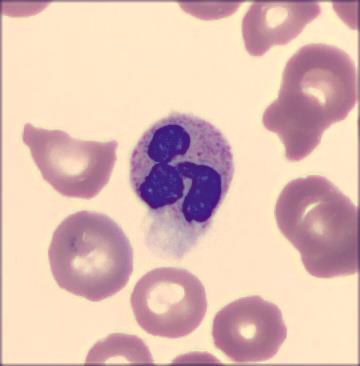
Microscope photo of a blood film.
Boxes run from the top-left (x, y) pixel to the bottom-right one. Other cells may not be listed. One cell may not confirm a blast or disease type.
Neutrophil: (127, 111) to (235, 260)